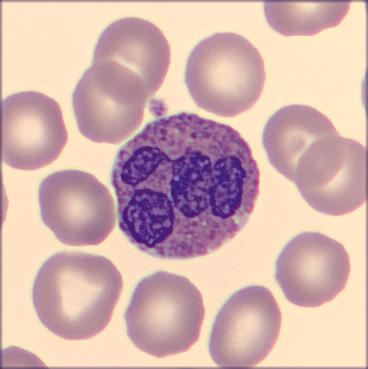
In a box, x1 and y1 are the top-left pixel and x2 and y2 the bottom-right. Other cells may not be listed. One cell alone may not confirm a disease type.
Stained blood film.
Eosinophil: x1=109 y1=110 x2=262 y2=261